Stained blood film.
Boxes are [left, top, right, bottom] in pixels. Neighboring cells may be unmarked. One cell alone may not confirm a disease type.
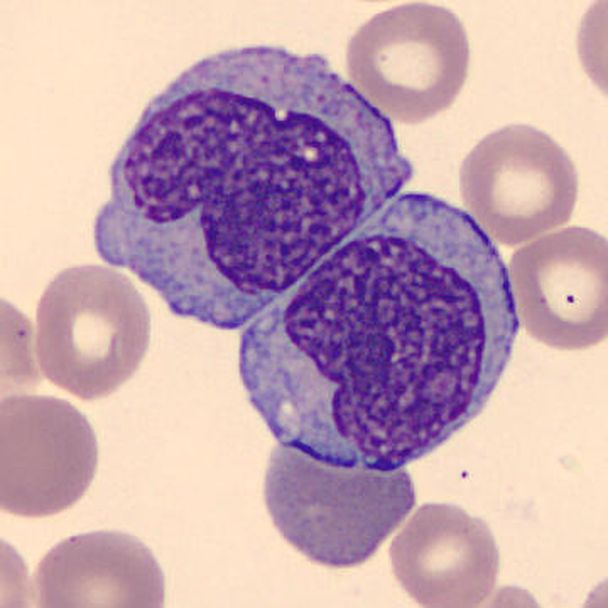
Monoblast: [99, 50, 395, 332]